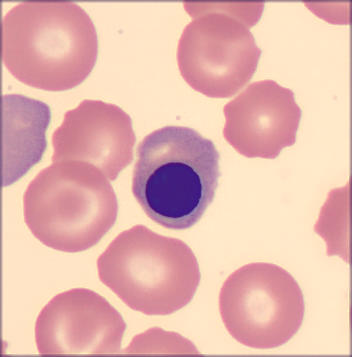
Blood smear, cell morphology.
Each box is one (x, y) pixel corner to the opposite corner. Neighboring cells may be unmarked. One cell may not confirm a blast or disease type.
(131, 125) to (221, 230): erythroblast